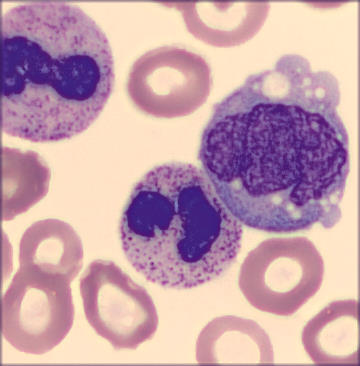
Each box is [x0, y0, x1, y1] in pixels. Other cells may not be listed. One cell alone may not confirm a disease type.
Blood smear, cell morphology.
3 cells are marked: neutrophil (2) and monocyte (1).
[0, 1, 116, 145]: neutrophil
[118, 160, 242, 292]: neutrophil
[199, 73, 341, 251]: monocyte